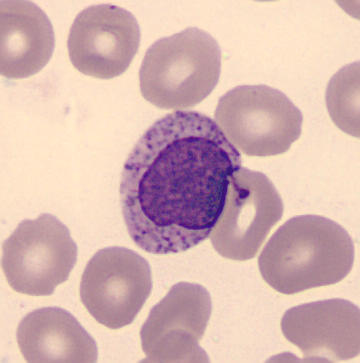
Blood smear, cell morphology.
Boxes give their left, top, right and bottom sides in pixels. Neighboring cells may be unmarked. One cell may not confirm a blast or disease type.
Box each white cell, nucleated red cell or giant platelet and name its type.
Myelocyte: left=117, top=109, right=240, bottom=256